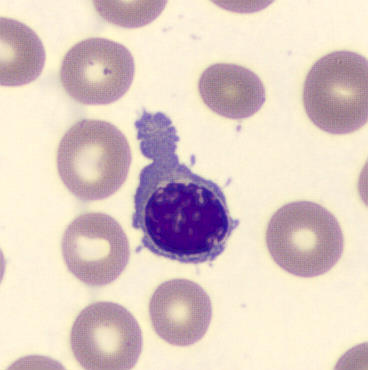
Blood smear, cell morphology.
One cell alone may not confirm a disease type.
Cell type: erythroblast.